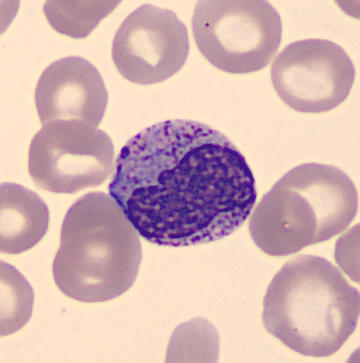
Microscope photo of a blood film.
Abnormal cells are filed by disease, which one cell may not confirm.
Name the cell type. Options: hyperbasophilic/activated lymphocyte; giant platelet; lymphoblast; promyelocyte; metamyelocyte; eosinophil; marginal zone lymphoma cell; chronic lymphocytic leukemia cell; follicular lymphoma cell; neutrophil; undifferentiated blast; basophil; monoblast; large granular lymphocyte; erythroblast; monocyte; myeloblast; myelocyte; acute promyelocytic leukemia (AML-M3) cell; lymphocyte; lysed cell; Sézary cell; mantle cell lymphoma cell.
Metamyelocyte.